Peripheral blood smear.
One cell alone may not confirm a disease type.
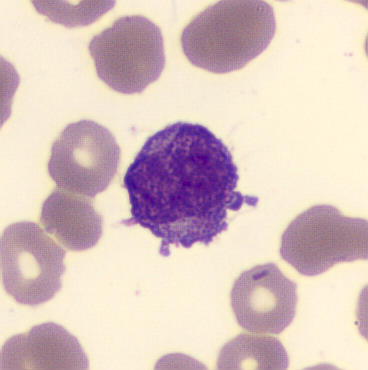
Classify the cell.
Acute promyelocytic leukemia (AML-M3) cell.